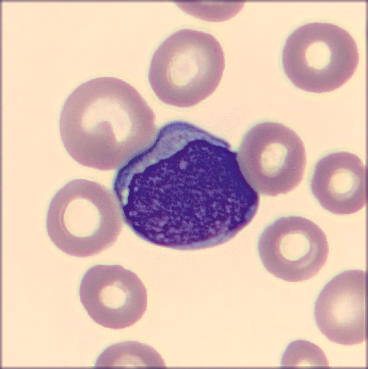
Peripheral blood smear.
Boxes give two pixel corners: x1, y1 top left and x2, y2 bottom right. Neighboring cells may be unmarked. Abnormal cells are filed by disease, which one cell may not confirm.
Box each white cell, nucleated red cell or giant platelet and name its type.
Undifferentiated blast: x1=113 y1=119 x2=260 y2=252